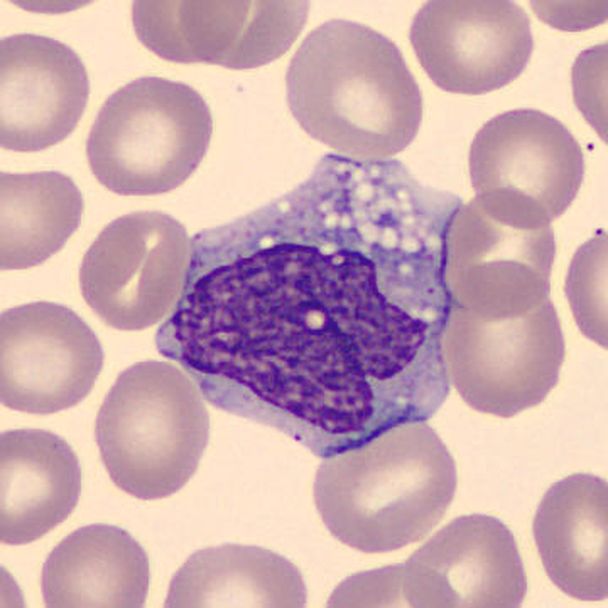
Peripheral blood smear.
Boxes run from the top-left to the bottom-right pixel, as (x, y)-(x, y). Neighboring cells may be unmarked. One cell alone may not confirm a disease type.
Monocyte: (153, 150)-(463, 461)